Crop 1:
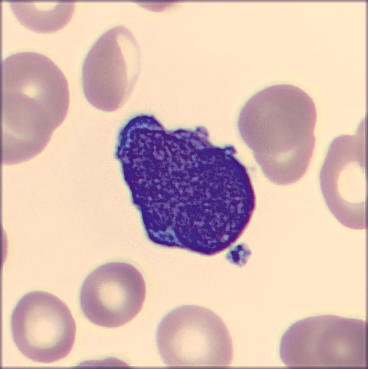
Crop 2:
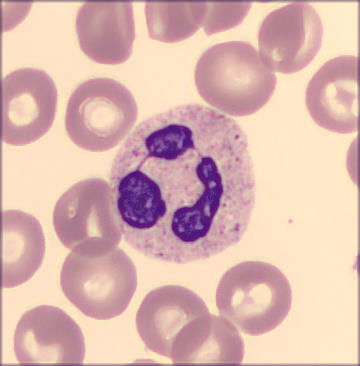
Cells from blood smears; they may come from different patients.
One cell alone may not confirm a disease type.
Crop 1: acute promyelocytic leukemia (AML-M3) cell
Crop 2: neutrophil